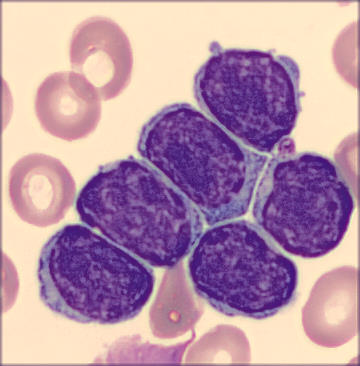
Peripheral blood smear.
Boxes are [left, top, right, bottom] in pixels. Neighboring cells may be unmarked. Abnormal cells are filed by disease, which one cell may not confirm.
6 cells are marked: chronic lymphocytic leukemia cell (6).
Chronic lymphocytic leukemia cell: [35, 224, 152, 327]
Chronic lymphocytic leukemia cell: [75, 156, 198, 266]
Chronic lymphocytic leukemia cell: [139, 109, 238, 204]
Chronic lymphocytic leukemia cell: [188, 216, 298, 320]
Chronic lymphocytic leukemia cell: [192, 44, 303, 152]
Chronic lymphocytic leukemia cell: [254, 148, 353, 258]